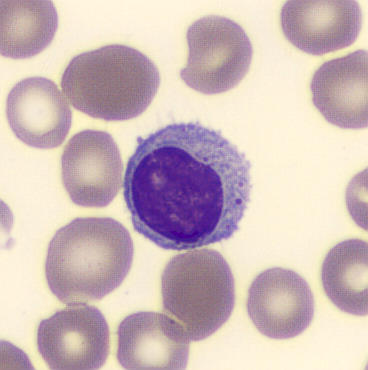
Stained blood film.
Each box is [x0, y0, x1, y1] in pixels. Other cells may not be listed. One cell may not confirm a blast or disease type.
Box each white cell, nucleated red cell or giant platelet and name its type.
Large granular lymphocyte: [123, 118, 254, 253]